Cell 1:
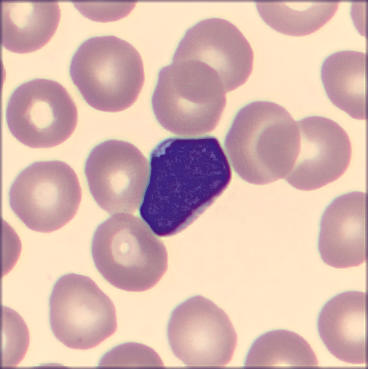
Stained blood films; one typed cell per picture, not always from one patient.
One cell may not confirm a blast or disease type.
Follicular lymphoma cell.
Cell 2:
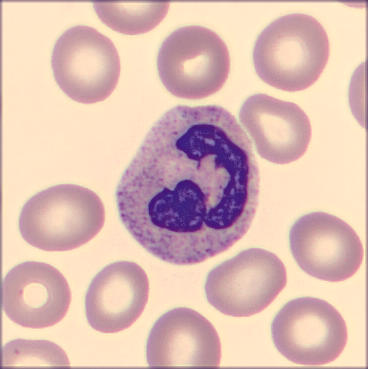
Neutrophil.
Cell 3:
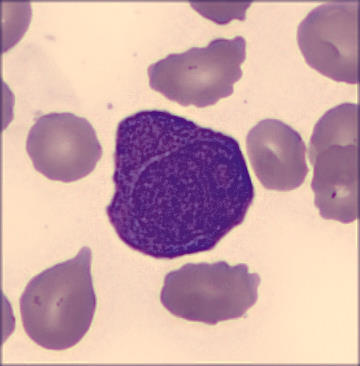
Acute promyelocytic leukemia (AML-M3) cell.
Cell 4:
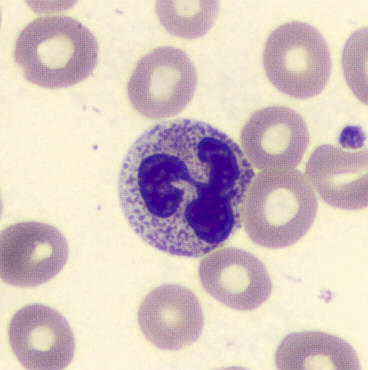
Neutrophil.
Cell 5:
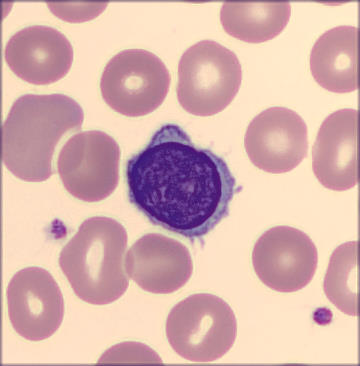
Lymphocyte.
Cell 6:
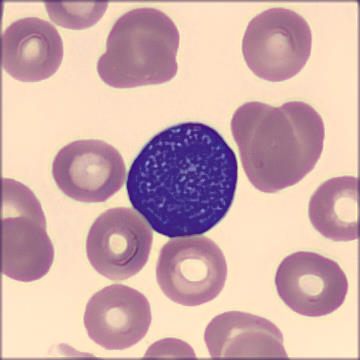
Undifferentiated blast.